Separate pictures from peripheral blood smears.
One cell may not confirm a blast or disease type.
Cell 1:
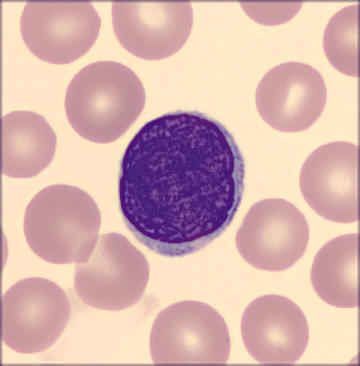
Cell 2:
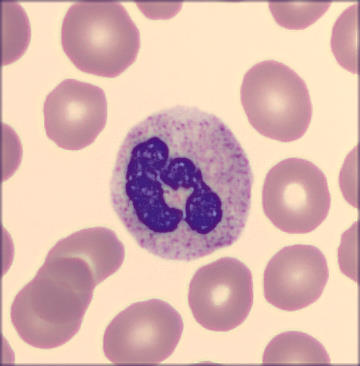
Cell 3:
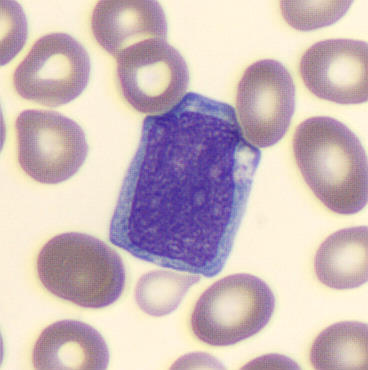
Cell 1: Sézary cell
Cell 2: neutrophil
Cell 3: myeloblast